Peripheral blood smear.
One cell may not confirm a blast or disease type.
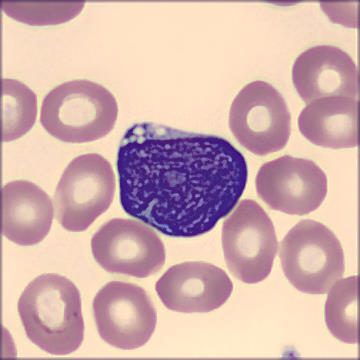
Cell type: lymphoblast.